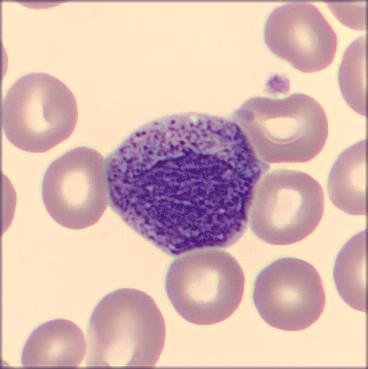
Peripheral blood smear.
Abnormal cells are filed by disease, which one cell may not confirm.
Myelocyte.